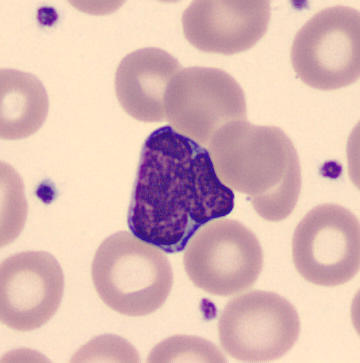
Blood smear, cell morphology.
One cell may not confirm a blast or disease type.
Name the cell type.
This is a chronic lymphocytic leukemia cell.